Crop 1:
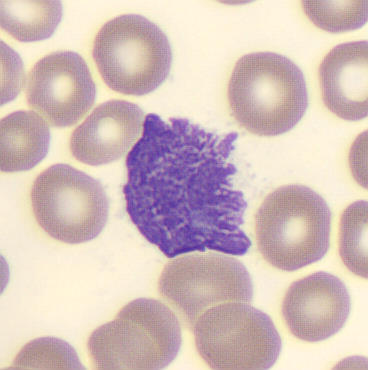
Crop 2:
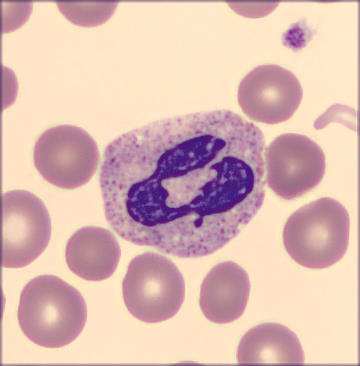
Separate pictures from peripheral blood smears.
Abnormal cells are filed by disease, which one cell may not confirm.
Crop 1: lysed cell
Crop 2: neutrophil